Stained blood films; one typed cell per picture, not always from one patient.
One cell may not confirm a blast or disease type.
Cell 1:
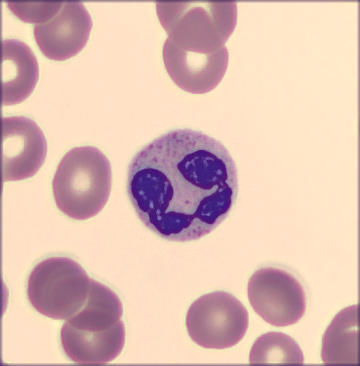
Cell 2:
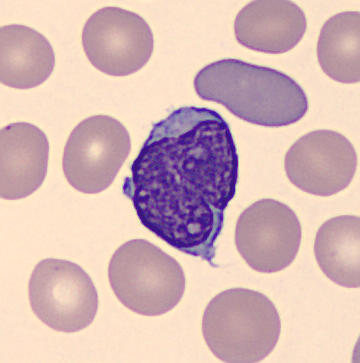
Cell 1: neutrophil
Cell 2: mantle cell lymphoma cell